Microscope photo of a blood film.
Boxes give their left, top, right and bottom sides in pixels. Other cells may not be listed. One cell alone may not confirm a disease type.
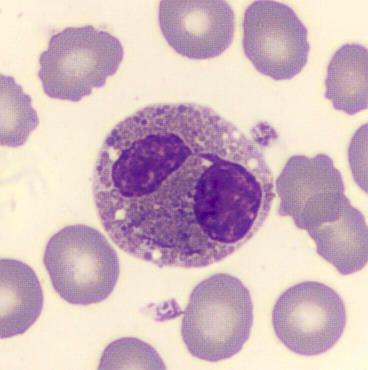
Eosinophil: left=90, top=99, right=274, bottom=272